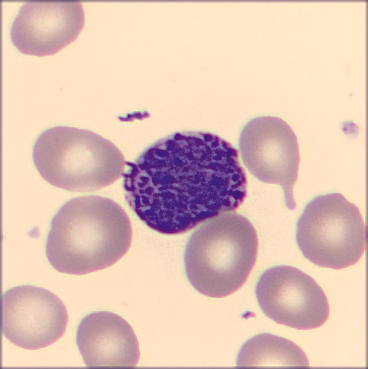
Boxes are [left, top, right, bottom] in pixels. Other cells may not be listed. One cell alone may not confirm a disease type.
Microscope photo of a blood film.
[123, 127, 246, 235]: basophil